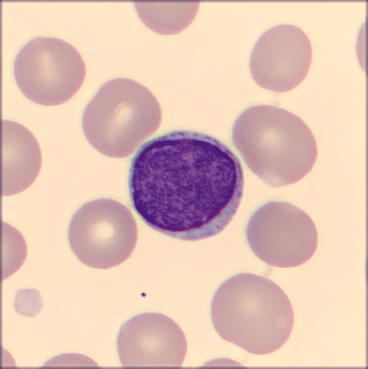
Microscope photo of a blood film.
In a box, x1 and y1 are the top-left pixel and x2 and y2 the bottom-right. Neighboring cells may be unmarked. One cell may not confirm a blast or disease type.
x1=127 y1=127 x2=244 y2=241: chronic lymphocytic leukemia cell